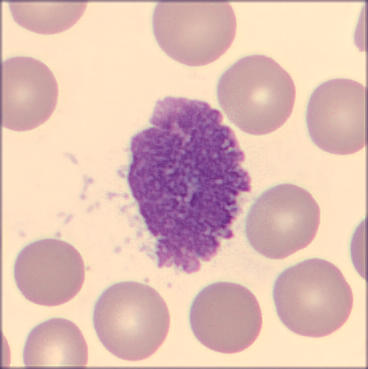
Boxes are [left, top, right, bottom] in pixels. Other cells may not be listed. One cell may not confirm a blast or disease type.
Peripheral blood smear.
Lysed cell: [125, 98, 251, 273]